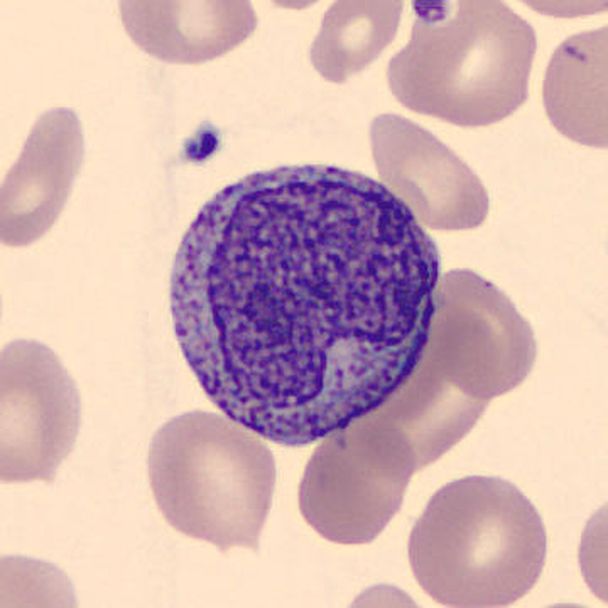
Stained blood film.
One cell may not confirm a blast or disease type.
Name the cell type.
The cell is a promyelocyte.